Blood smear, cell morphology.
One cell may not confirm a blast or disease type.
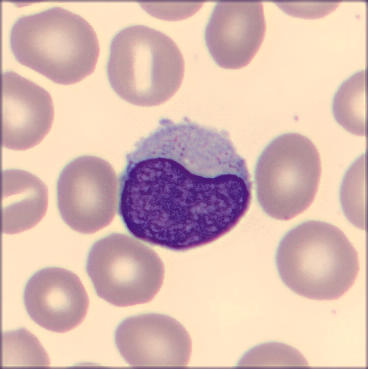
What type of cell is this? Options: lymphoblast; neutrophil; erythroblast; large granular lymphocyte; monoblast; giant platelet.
Large granular lymphocyte.